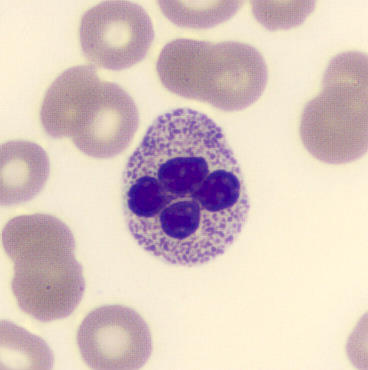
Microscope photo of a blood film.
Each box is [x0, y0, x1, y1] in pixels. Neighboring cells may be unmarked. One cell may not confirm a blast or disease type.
Neutrophil: [120, 107, 254, 269]